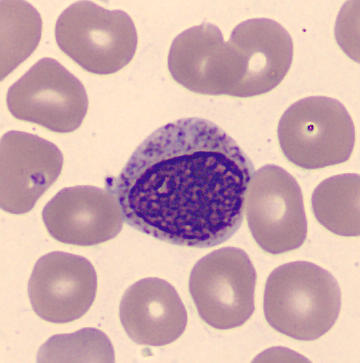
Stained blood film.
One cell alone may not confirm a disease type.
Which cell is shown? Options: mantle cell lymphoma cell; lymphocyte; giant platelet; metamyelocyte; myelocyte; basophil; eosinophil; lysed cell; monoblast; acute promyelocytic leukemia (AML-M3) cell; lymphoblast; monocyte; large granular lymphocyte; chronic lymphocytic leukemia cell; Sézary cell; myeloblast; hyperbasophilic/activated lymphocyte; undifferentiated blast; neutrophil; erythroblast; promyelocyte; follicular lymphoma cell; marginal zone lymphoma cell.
The cell is a myelocyte.